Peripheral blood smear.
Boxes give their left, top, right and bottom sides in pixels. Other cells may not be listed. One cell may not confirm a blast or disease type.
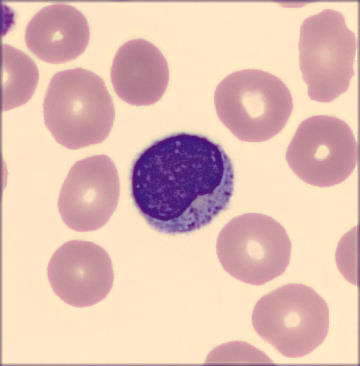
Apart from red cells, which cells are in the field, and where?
Large granular lymphocyte: left=128, top=130, right=236, bottom=236